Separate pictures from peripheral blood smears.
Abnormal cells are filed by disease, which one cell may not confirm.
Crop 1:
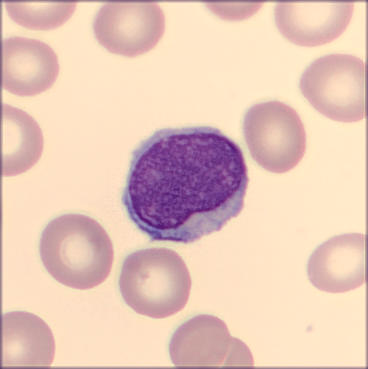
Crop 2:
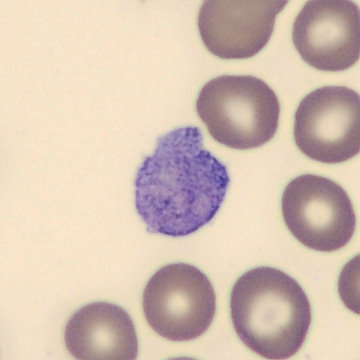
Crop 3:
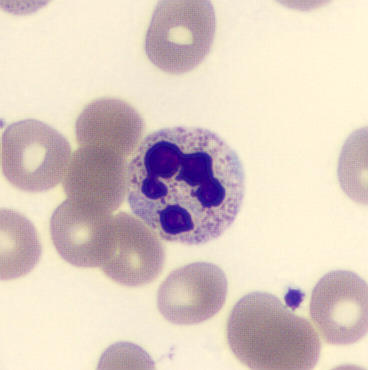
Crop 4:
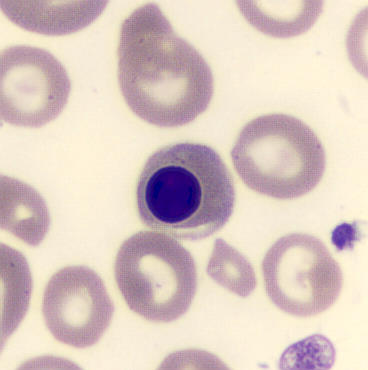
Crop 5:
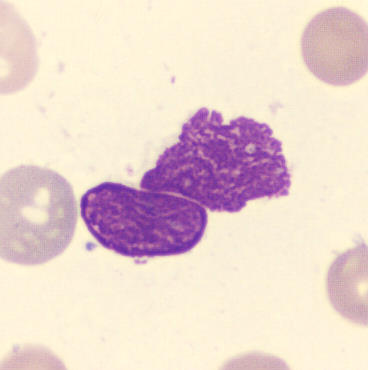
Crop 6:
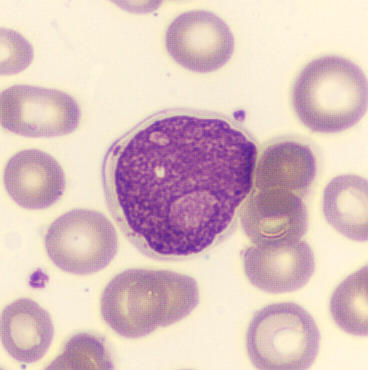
Crop 1: marginal zone lymphoma cell
Crop 2: giant platelet
Crop 3: neutrophil
Crop 4: erythroblast
Crop 5: lysed cell
Crop 6: lymphoblast